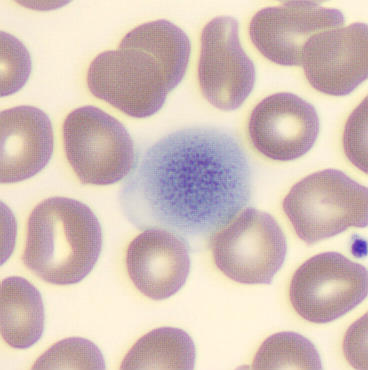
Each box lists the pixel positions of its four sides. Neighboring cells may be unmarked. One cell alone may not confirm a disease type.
Microscope photo of a blood film.
Giant platelet: left=139, top=123, right=252, bottom=234